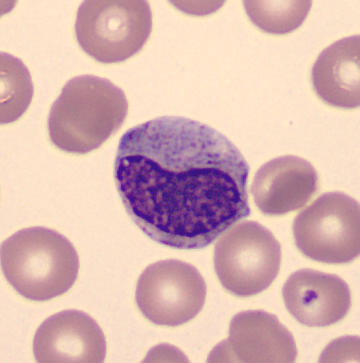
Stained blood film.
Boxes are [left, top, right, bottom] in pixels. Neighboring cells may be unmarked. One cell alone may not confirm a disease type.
[111, 114, 252, 253]: metamyelocyte